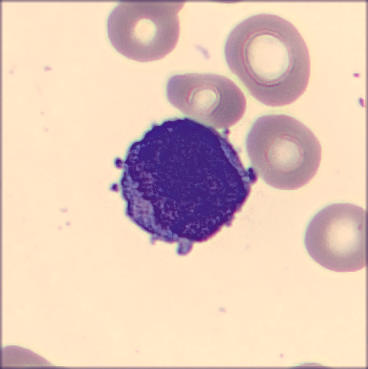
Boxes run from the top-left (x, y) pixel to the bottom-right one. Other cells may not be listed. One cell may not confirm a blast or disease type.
Stained blood film.
Acute promyelocytic leukemia (AML-M3) cell: (117, 116) to (253, 255)